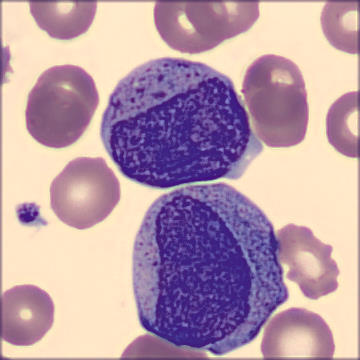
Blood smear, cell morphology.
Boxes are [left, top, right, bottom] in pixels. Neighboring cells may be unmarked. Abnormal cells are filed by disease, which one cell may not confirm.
[98, 56, 260, 190]: acute promyelocytic leukemia (AML-M3) cell
[129, 181, 288, 356]: acute promyelocytic leukemia (AML-M3) cell